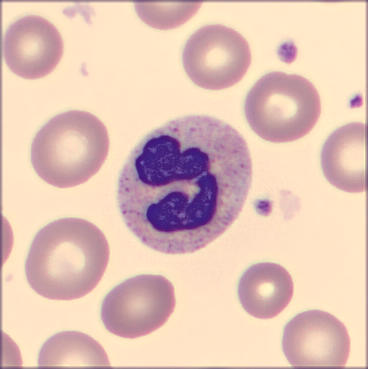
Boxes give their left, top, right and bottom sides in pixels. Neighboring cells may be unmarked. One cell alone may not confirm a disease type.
Microscope photo of a blood film.
left=114, top=115, right=253, bottom=257: neutrophil